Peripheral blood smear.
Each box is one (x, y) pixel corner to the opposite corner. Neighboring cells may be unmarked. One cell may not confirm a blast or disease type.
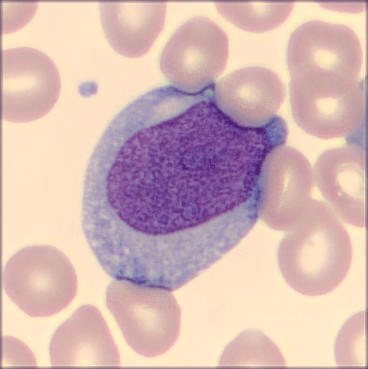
(79, 78) to (281, 295): monoblast